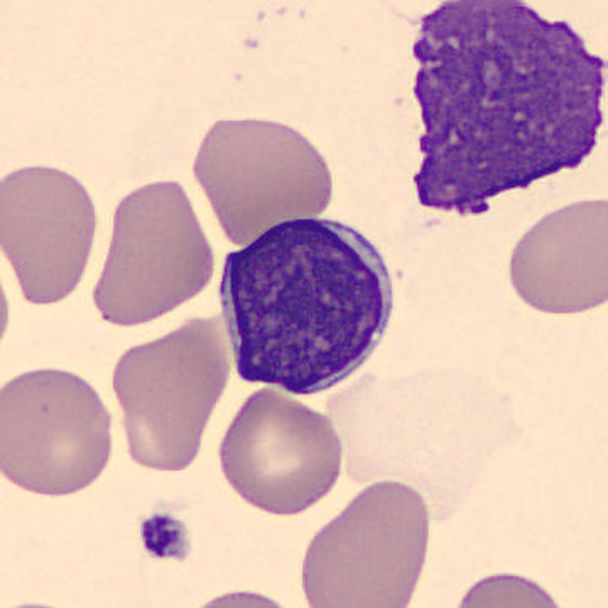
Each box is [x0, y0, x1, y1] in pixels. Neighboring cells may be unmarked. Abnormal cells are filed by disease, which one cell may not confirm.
Peripheral blood smear.
Chronic lymphocytic leukemia cell: [217, 214, 396, 396]
Myelocyte: [402, 0, 574, 244]